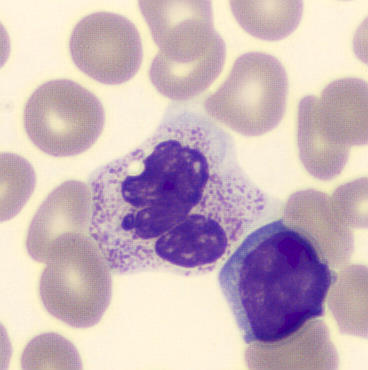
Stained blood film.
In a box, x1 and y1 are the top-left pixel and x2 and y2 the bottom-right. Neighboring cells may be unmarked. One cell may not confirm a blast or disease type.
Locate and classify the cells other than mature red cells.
Neutrophil: x1=87 y1=109 x2=266 y2=280
Lymphocyte: x1=219 y1=220 x2=333 y2=347